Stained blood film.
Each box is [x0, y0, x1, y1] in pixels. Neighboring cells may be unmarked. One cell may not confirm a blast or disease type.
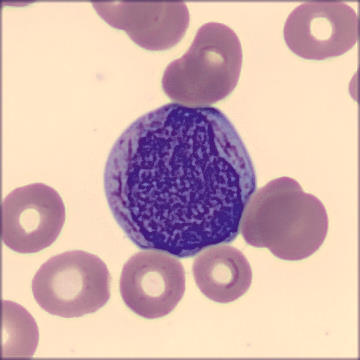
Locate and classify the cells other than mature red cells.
Acute promyelocytic leukemia (AML-M3) cell: [101, 102, 256, 259]